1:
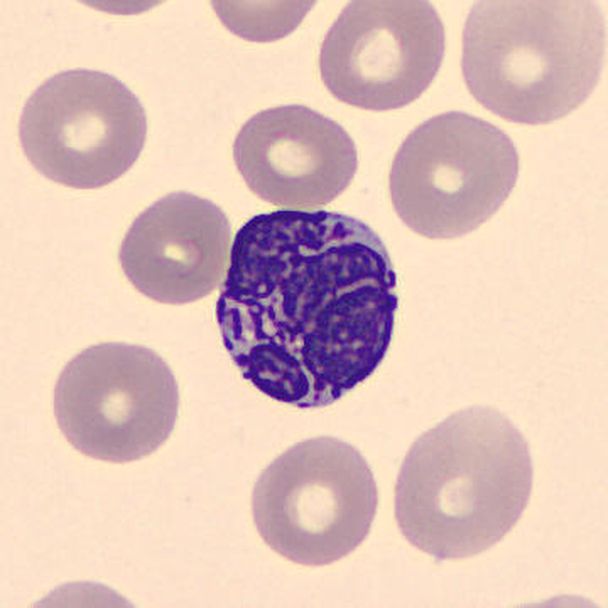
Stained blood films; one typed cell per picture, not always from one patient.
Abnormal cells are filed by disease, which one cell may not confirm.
Basophil.
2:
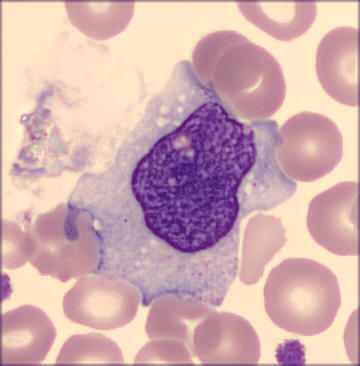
Monocyte.